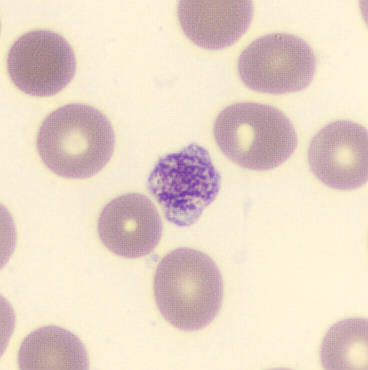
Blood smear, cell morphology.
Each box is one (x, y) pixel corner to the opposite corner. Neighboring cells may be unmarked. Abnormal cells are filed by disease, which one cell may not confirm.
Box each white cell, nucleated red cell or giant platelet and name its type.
Giant platelet: (147, 141) to (221, 227)